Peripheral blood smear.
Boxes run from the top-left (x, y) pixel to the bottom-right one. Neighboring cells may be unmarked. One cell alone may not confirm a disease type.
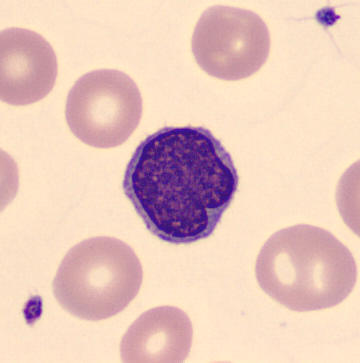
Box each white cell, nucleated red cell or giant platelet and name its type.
Marginal zone lymphoma cell: (122, 123) to (239, 244)